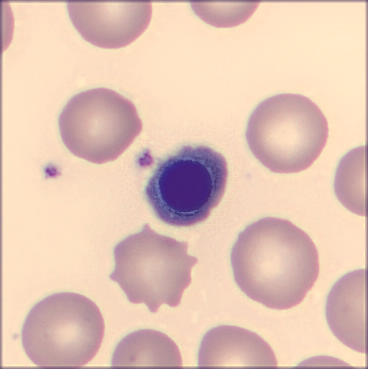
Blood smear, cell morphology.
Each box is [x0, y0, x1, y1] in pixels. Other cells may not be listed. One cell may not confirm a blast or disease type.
Erythroblast: [142, 142, 230, 227]